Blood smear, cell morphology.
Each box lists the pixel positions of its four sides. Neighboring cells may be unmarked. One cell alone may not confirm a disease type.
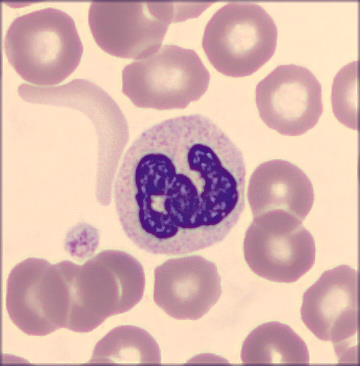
Neutrophil: left=112, top=114, right=247, bottom=257